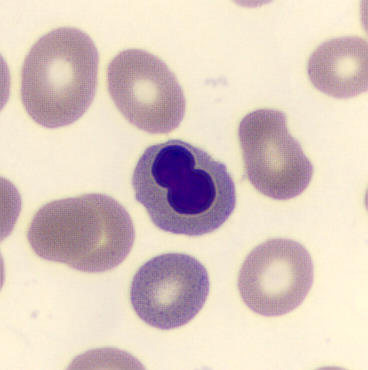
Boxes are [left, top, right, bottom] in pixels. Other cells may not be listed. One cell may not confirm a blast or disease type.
Peripheral blood smear.
Erythroblast: [131, 137, 237, 238]